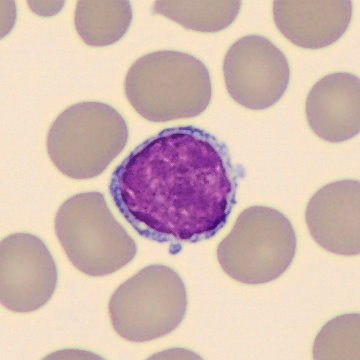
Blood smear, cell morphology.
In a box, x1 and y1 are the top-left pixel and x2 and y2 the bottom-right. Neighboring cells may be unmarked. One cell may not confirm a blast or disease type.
x1=107 y1=119 x2=240 y2=248: chronic lymphocytic leukemia cell